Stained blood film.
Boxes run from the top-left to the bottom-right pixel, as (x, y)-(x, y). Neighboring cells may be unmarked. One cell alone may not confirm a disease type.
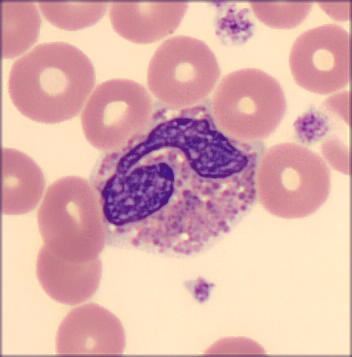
(91, 104)-(261, 259): eosinophil